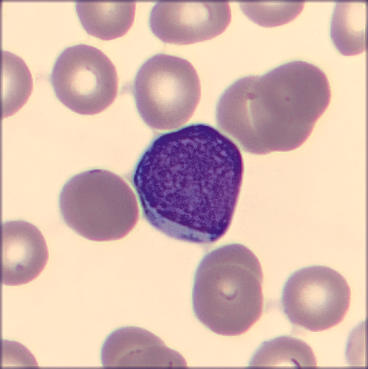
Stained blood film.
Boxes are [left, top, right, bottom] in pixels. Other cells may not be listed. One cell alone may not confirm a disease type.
Undifferentiated blast: [130, 122, 244, 245]